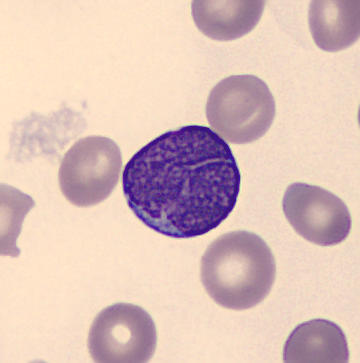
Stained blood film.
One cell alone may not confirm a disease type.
Cell type: lymphoblast.